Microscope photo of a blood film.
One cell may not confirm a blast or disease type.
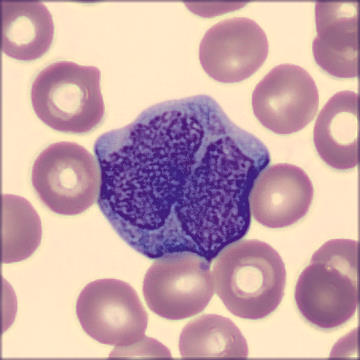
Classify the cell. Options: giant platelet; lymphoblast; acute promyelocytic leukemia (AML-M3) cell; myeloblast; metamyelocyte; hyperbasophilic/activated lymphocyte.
The cell is an acute promyelocytic leukemia (AML-M3) cell.